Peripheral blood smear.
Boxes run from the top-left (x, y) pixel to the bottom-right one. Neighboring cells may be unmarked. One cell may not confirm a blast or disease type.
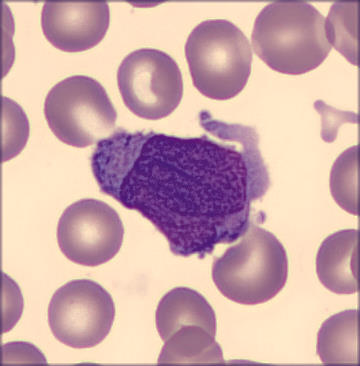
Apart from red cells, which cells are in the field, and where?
Acute promyelocytic leukemia (AML-M3) cell: (89, 109) to (265, 258)